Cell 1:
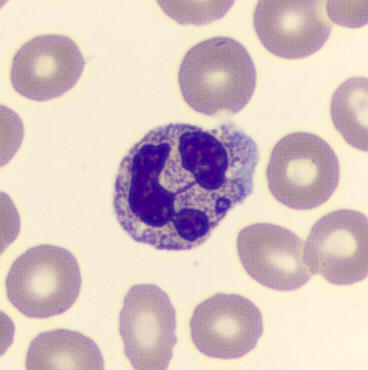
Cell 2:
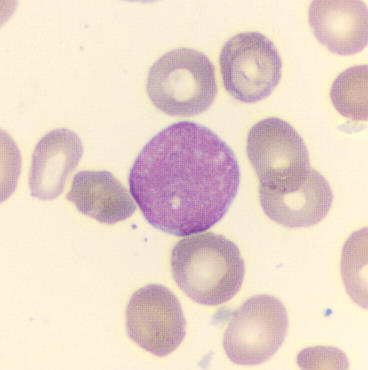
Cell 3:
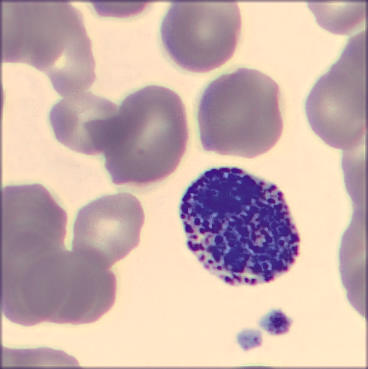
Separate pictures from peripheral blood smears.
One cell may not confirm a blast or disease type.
Cell 1: neutrophil
Cell 2: lymphoblast
Cell 3: basophil